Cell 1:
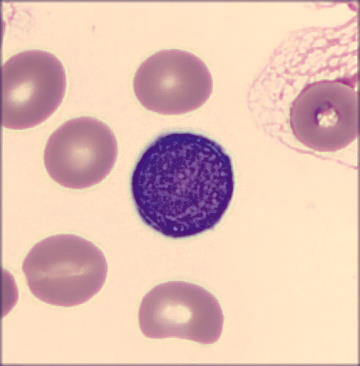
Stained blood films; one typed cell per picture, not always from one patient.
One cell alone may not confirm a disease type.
Lymphoblast.
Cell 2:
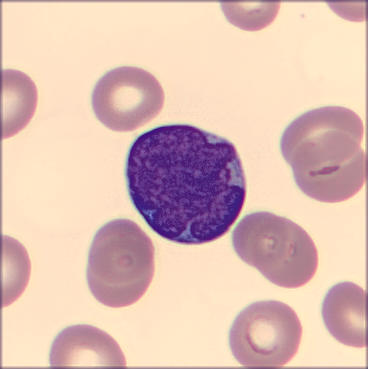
Lymphoblast.